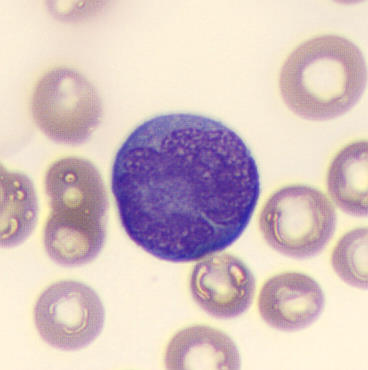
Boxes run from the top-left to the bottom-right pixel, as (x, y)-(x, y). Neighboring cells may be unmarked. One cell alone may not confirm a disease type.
Peripheral blood smear.
(108, 108)-(265, 266): acute promyelocytic leukemia (AML-M3) cell